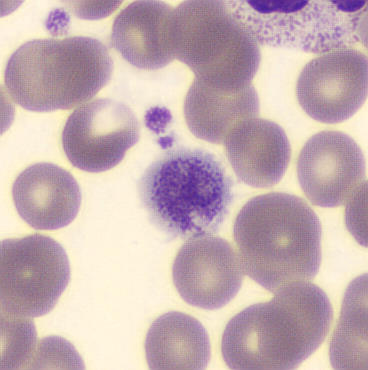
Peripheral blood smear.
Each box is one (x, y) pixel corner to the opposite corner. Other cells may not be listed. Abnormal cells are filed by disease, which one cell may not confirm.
Giant platelet: (139, 149) to (233, 240)